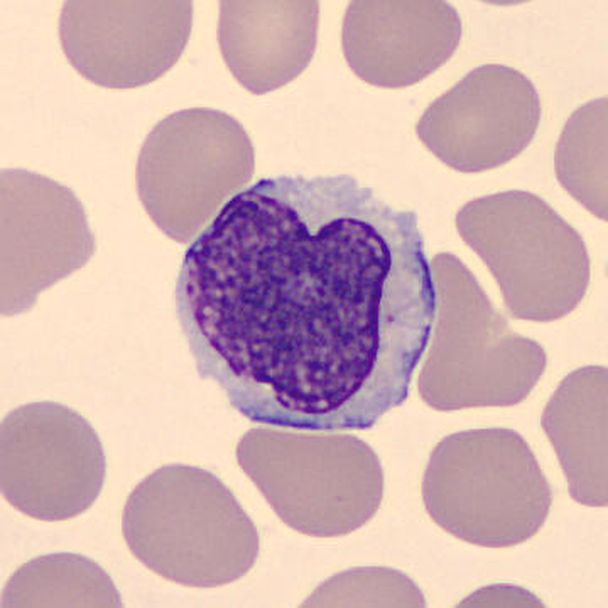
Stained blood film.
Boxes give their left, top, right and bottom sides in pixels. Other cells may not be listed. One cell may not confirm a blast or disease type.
Marginal zone lymphoma cell: left=173, top=167, right=432, bottom=436